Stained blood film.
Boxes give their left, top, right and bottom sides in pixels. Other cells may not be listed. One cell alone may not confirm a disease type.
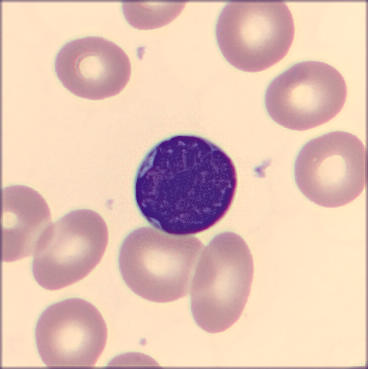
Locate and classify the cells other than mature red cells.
Lymphoblast: left=131, top=132, right=237, bottom=236